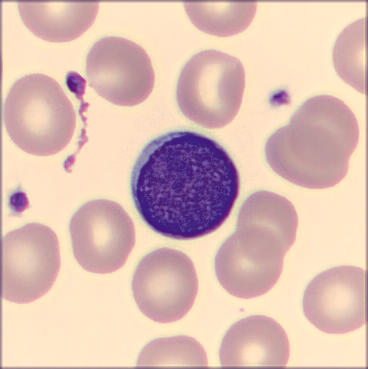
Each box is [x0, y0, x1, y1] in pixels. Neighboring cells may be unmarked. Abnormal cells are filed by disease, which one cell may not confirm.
Stained blood film.
Chronic lymphocytic leukemia cell: [129, 129, 241, 240]